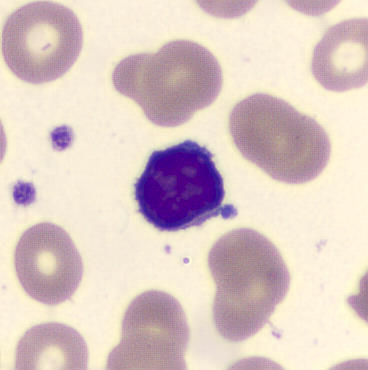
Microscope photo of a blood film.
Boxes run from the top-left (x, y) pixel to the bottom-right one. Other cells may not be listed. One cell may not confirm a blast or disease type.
(132, 136) to (226, 232): lymphocyte